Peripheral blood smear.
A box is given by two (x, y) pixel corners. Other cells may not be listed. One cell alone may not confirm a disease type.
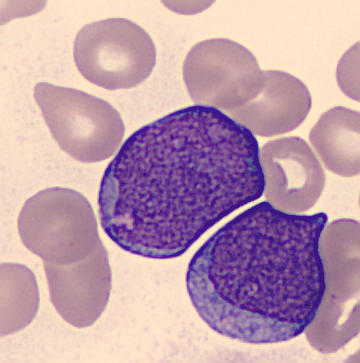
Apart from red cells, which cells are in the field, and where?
Myeloblast: (96, 104)-(265, 260)
Myeloblast: (183, 200)-(329, 345)